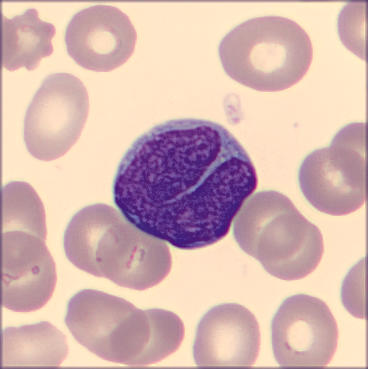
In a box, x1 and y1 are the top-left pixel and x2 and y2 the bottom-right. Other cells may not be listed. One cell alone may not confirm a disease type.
Microscope photo of a blood film.
Lymphoblast: x1=111 y1=115 x2=257 y2=250